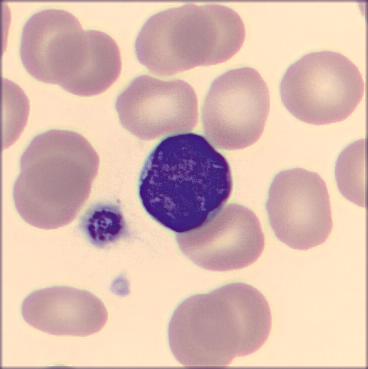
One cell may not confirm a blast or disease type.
Microscope photo of a blood film.
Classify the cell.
This is a chronic lymphocytic leukemia cell.